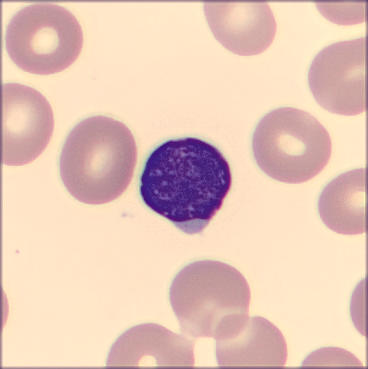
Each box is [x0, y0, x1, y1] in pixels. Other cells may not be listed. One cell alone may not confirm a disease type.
Blood smear, cell morphology.
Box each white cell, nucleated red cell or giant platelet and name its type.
Lymphocyte: [138, 134, 232, 235]